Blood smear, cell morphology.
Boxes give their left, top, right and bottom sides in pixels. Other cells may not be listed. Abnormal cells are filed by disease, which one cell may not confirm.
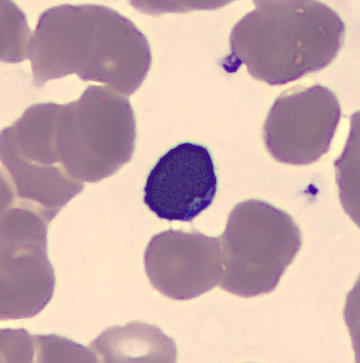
Sézary cell: left=142, top=137, right=218, bottom=221